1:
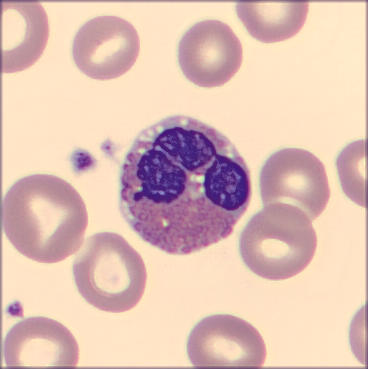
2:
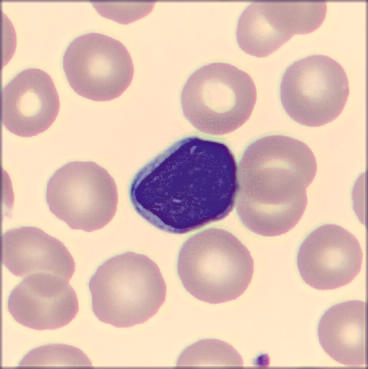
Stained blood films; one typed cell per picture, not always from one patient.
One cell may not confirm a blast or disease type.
1: eosinophil
2: chronic lymphocytic leukemia cell